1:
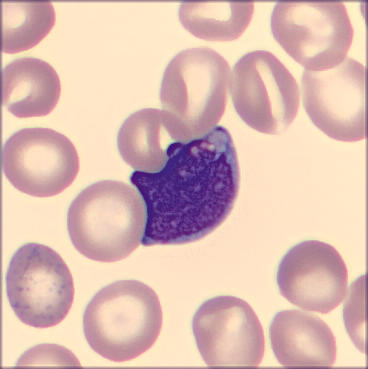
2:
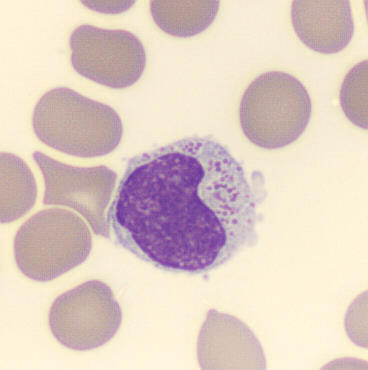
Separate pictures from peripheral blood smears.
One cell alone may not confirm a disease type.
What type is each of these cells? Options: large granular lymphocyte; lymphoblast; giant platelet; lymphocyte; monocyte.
1: lymphoblast
2: large granular lymphocyte